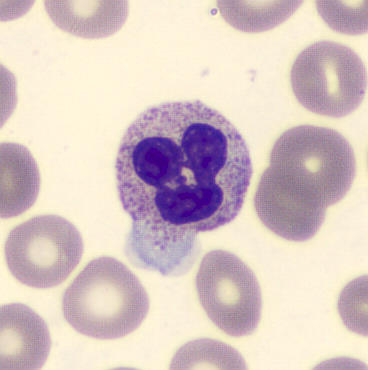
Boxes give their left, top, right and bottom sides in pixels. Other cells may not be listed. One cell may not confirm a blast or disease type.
Blood smear, cell morphology.
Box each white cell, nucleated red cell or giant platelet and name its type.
Neutrophil: left=110, top=98, right=252, bottom=278